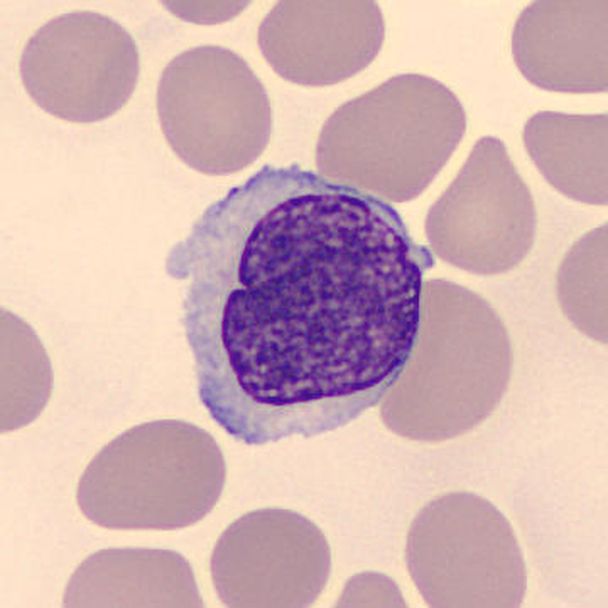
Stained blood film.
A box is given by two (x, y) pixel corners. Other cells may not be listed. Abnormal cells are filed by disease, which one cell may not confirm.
Marginal zone lymphoma cell: (167, 160)-(424, 449)